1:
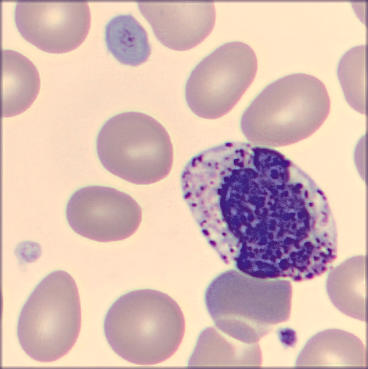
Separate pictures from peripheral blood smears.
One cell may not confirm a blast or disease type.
Basophil.
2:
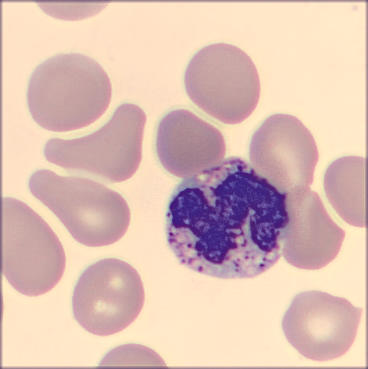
Basophil.
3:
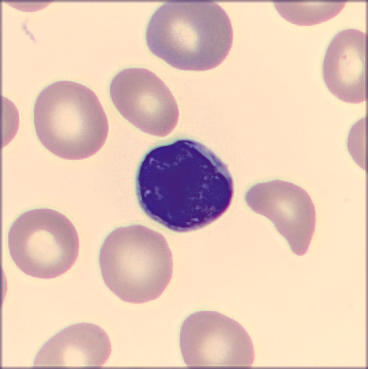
Chronic lymphocytic leukemia cell.